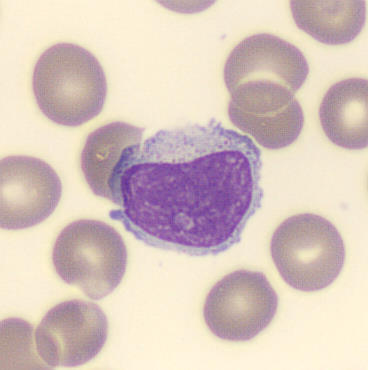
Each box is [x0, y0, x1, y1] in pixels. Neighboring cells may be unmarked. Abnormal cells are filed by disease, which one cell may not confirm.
Stained blood film.
Large granular lymphocyte: [105, 118, 266, 260]